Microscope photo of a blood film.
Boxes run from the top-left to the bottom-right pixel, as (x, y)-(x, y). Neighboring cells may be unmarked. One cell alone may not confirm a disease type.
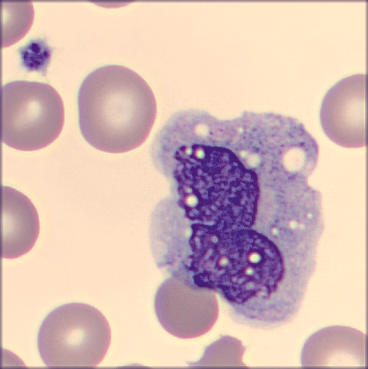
Monocyte: (148, 103)-(325, 331)